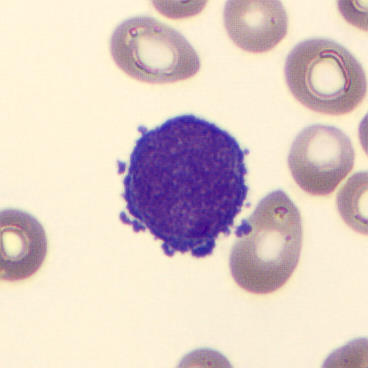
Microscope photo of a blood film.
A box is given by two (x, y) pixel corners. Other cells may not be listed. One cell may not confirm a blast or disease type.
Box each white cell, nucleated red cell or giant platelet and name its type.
Acute promyelocytic leukemia (AML-M3) cell: (118, 111)-(254, 259)